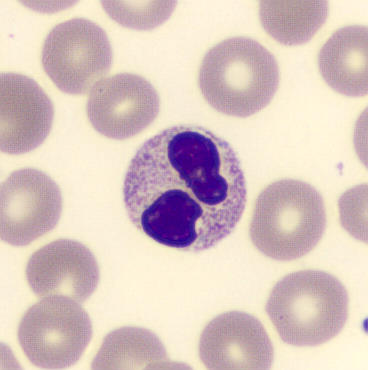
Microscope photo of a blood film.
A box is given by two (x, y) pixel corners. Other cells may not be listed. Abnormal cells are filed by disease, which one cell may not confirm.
Neutrophil: (121, 122)-(249, 253)